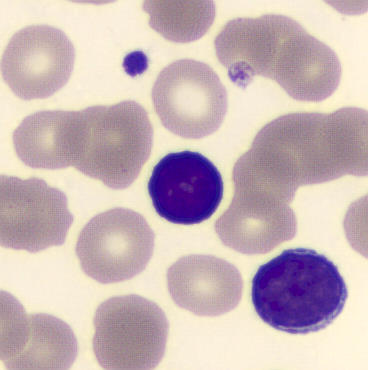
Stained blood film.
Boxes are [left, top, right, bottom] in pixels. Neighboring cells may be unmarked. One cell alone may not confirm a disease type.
Chronic lymphocytic leukemia cell: [146, 147, 226, 225]
Chronic lymphocytic leukemia cell: [248, 244, 351, 334]